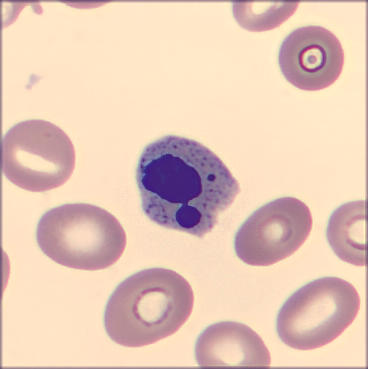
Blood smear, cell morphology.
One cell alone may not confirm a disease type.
Cell type: erythroblast.